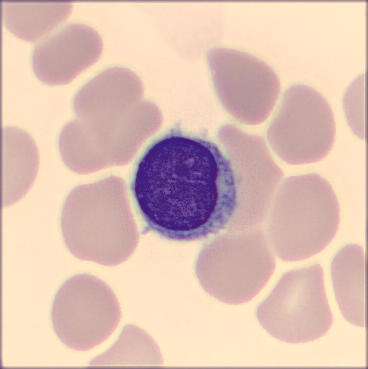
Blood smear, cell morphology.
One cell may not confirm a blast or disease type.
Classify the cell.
The cell is a marginal zone lymphoma cell.